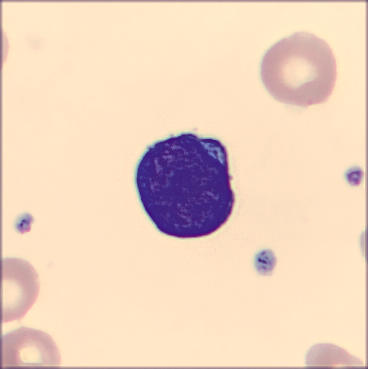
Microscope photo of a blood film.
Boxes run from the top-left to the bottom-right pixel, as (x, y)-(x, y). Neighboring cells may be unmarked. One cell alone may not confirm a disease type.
(133, 129)-(234, 239): lymphoblast